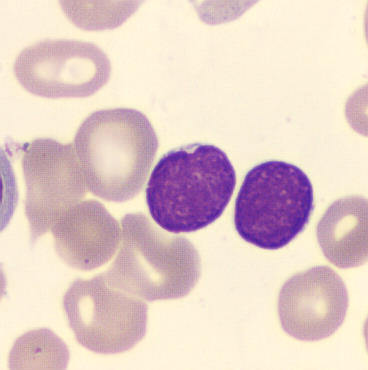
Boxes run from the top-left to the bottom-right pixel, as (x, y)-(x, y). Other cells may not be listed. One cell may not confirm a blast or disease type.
Stained blood film.
Follicular lymphoma cell: (145, 139)-(236, 234)
Follicular lymphoma cell: (232, 155)-(315, 250)